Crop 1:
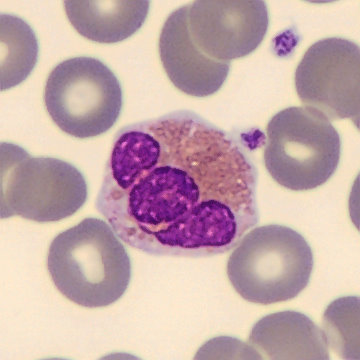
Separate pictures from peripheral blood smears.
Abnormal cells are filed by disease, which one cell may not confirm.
Eosinophil.
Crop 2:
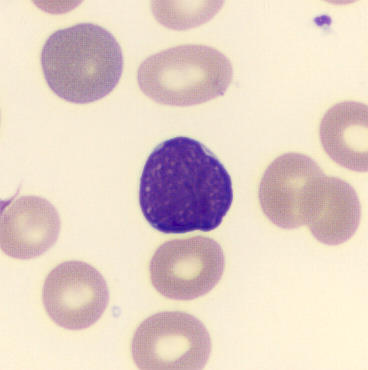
Mantle cell lymphoma cell.
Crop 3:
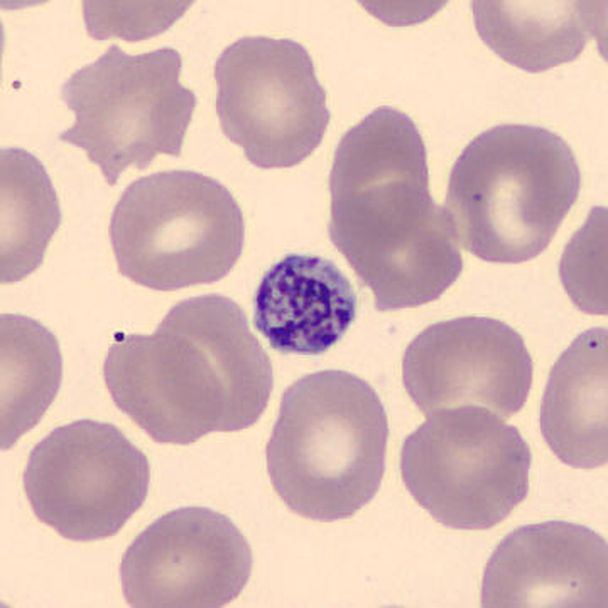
Giant platelet.
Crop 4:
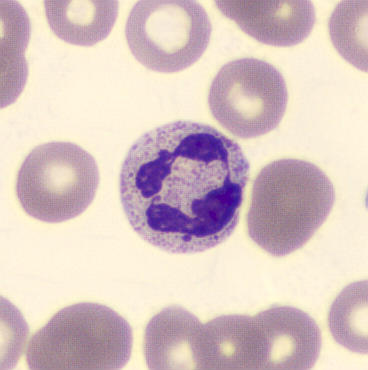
Neutrophil.